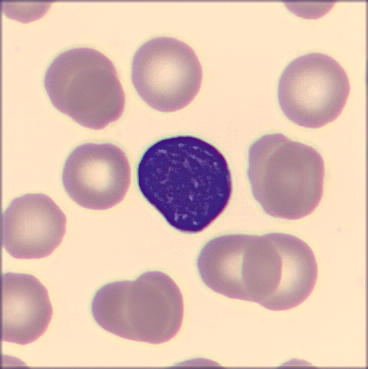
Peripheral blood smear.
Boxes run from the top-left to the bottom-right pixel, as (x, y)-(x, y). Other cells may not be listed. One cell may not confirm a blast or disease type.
Lymphoblast: (135, 132)-(232, 234)